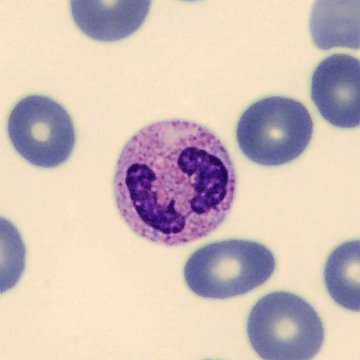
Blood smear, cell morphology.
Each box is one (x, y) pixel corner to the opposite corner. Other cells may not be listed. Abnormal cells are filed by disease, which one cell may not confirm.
(111, 116) to (240, 248): neutrophil